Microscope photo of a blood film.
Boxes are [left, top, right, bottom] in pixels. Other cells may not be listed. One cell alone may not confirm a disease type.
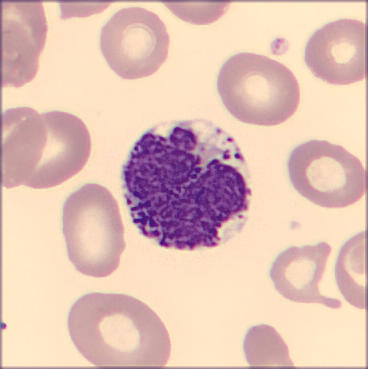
Basophil: [119, 118, 252, 253]